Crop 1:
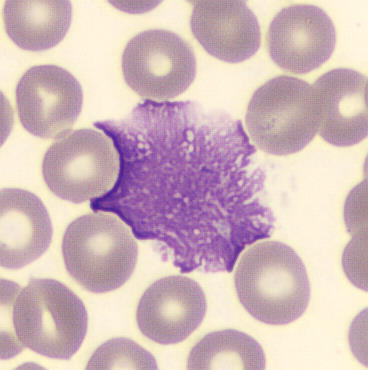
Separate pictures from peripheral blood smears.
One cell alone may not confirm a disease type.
Lysed cell.
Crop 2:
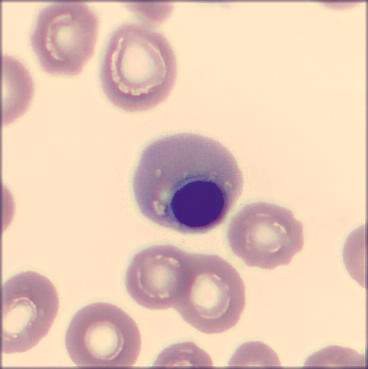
Erythroblast.